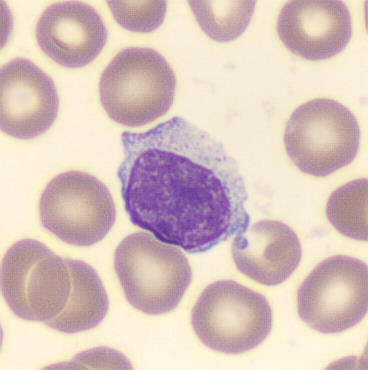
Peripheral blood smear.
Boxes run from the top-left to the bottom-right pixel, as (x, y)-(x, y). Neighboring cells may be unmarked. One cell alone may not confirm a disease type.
Large granular lymphocyte: (116, 113)-(249, 256)